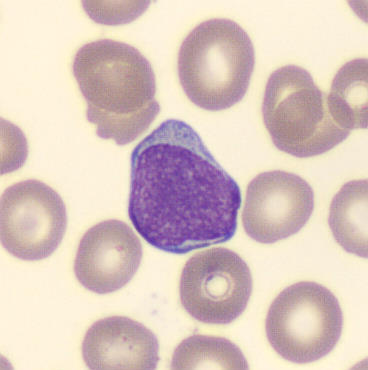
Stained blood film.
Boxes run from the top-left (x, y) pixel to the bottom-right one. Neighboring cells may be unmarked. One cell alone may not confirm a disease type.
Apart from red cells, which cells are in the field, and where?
Undifferentiated blast: (125, 118) to (242, 258)